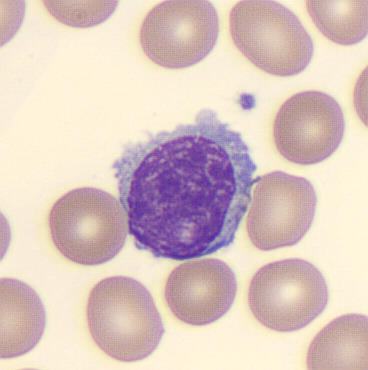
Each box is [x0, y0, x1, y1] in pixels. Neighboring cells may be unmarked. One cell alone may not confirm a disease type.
Microscope photo of a blood film.
Mantle cell lymphoma cell: [111, 111, 259, 264]